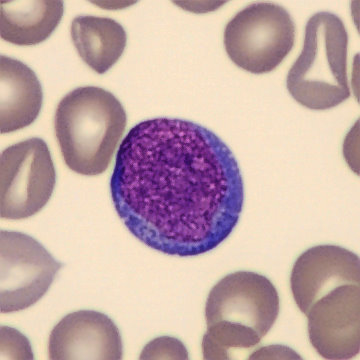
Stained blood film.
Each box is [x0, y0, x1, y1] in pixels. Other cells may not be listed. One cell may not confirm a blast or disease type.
Undifferentiated blast: [105, 114, 246, 259]